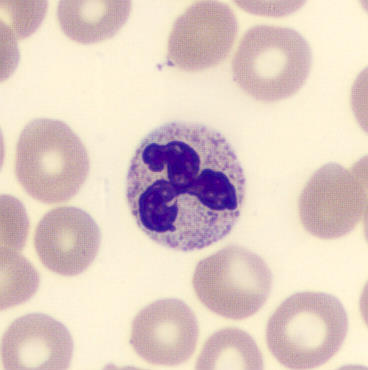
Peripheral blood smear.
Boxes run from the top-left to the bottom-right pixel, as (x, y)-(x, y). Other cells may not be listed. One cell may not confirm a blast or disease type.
Neutrophil: (124, 118)-(248, 253)